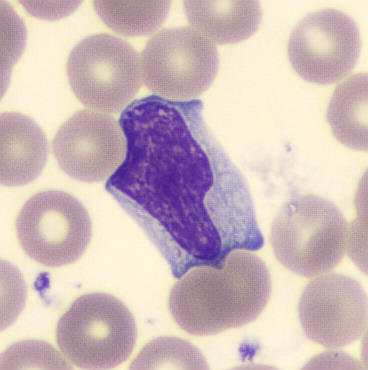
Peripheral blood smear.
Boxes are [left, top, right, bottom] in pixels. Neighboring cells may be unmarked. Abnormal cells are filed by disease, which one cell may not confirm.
[103, 89, 261, 279]: hyperbasophilic/activated lymphocyte